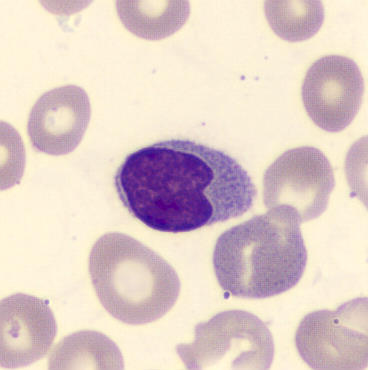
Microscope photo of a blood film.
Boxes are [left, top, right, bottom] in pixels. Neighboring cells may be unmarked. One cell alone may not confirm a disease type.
Lymphocyte: [114, 135, 257, 235]